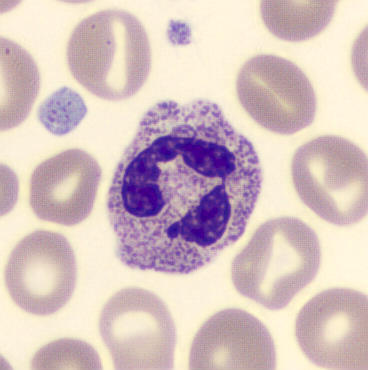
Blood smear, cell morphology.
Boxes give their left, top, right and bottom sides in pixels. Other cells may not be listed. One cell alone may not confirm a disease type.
Neutrophil: left=103, top=98, right=264, bottom=277